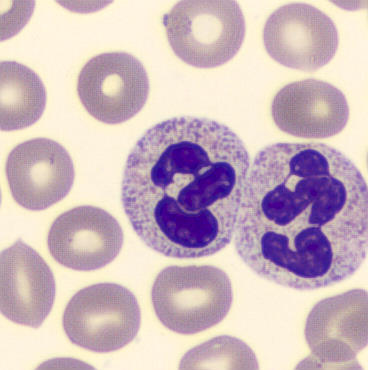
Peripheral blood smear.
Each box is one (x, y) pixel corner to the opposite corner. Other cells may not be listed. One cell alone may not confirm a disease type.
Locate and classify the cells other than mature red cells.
Neutrophil: (118, 113) to (253, 262)
Neutrophil: (234, 138) to (368, 294)